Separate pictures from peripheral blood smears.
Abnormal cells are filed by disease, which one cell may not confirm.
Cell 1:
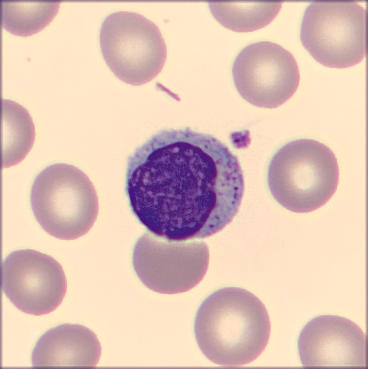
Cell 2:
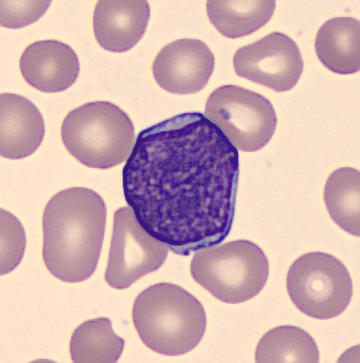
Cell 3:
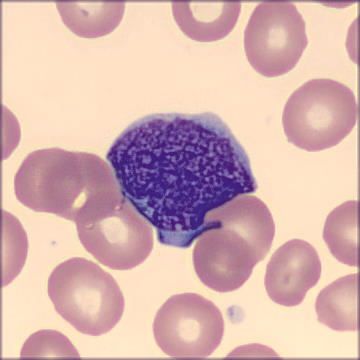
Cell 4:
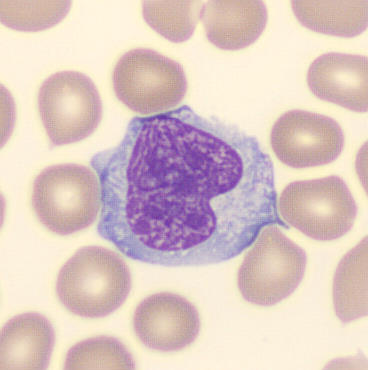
Cell 1: large granular lymphocyte
Cell 2: lymphoblast
Cell 3: undifferentiated blast
Cell 4: hyperbasophilic/activated lymphocyte